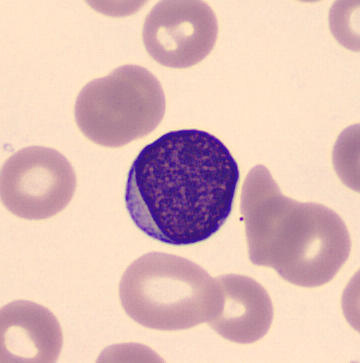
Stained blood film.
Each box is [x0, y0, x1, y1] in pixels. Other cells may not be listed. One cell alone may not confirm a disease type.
Lymphocyte: [124, 126, 239, 247]